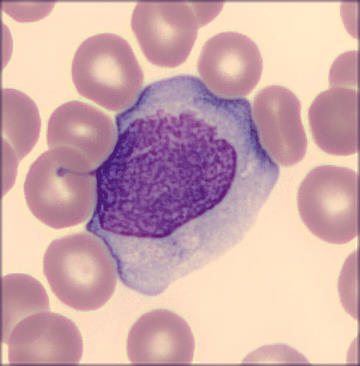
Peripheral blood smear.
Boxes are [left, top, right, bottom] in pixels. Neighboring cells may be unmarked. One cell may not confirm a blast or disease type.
[85, 69, 278, 287]: hyperbasophilic/activated lymphocyte